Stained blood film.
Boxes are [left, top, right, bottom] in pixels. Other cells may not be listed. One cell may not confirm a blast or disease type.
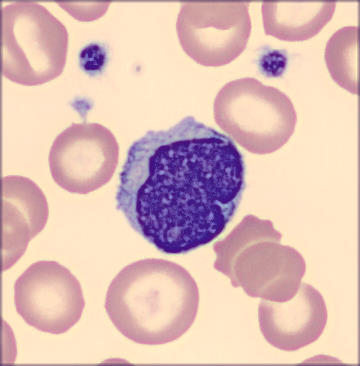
Follicular lymphoma cell: [114, 116, 248, 256]